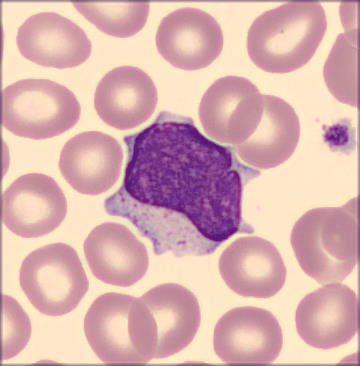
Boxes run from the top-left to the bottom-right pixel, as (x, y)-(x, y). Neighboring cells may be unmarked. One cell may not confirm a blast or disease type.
Blood smear, cell morphology.
Large granular lymphocyte: (108, 110)-(243, 259)